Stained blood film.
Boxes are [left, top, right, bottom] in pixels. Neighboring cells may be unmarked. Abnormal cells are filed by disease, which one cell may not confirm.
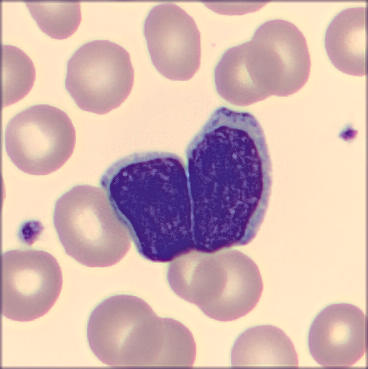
[99, 149, 190, 261]: chronic lymphocytic leukemia cell
[183, 104, 272, 252]: chronic lymphocytic leukemia cell